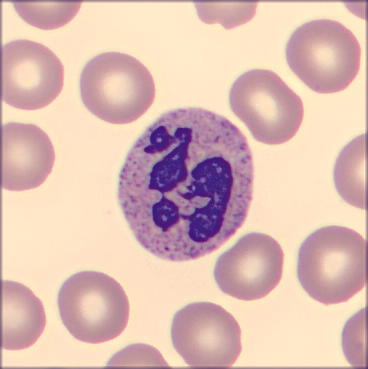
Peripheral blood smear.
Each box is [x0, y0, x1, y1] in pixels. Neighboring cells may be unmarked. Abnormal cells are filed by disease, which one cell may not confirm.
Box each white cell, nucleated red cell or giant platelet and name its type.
Neutrophil: [115, 104, 255, 262]